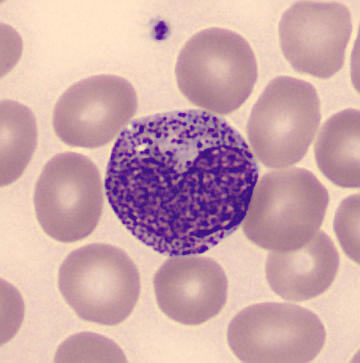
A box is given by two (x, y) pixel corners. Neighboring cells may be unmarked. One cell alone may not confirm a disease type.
Stained blood film.
Metamyelocyte: (103, 105)-(259, 256)